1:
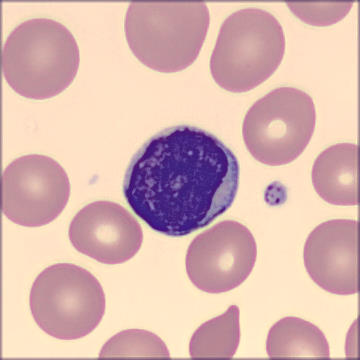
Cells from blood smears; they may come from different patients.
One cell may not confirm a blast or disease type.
Chronic lymphocytic leukemia cell.
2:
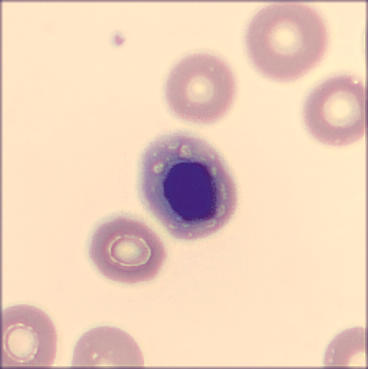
Erythroblast.
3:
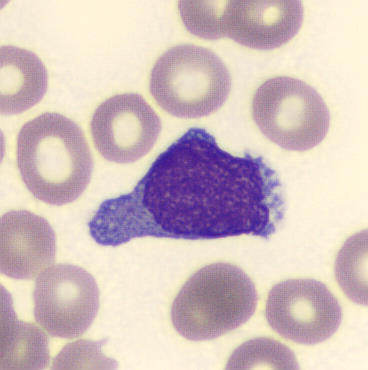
Undifferentiated blast.
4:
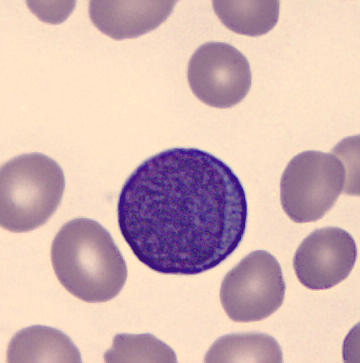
Myeloblast.